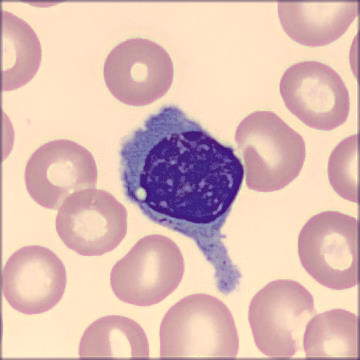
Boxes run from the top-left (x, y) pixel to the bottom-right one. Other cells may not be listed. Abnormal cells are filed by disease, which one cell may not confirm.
Microscope photo of a blood film.
Large granular lymphocyte: (119, 103) to (244, 265)